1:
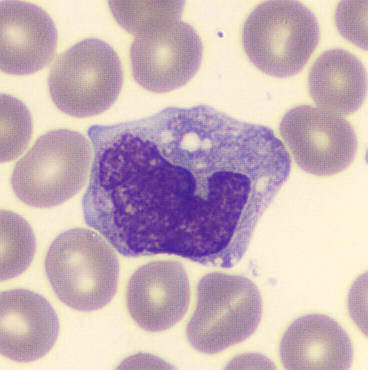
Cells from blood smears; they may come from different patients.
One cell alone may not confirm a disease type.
Monocyte.
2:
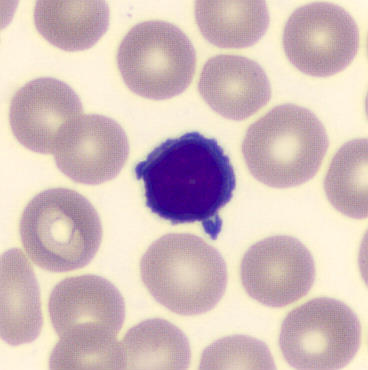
Lymphocyte.